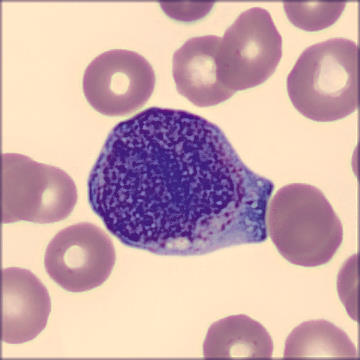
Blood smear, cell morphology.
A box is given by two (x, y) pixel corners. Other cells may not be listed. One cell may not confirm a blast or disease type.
Acute promyelocytic leukemia (AML-M3) cell: (85, 104)-(270, 259)